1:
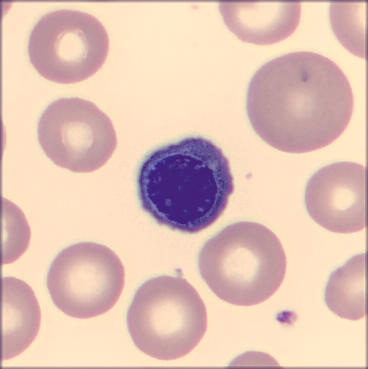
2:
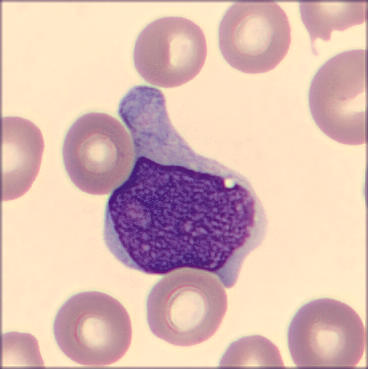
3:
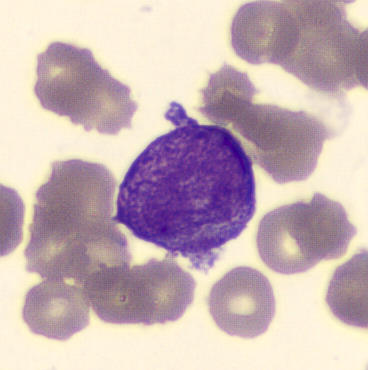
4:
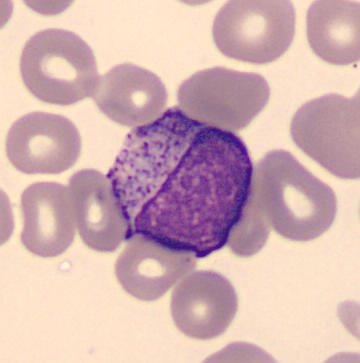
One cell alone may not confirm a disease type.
Cells from blood smears; they may come from different patients.
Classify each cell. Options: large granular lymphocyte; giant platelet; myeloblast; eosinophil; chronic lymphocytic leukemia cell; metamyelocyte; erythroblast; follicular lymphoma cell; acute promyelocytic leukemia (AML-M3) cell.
1: erythroblast
2: myeloblast
3: acute promyelocytic leukemia (AML-M3) cell
4: large granular lymphocyte